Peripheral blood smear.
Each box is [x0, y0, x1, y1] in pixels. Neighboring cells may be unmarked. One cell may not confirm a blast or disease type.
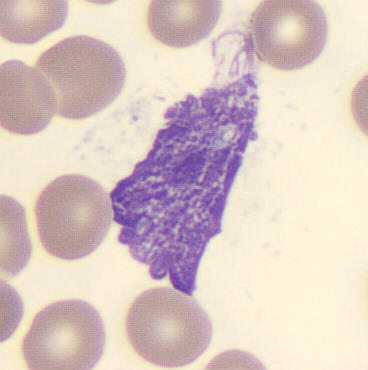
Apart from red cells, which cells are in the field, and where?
Lysed cell: [108, 87, 258, 295]